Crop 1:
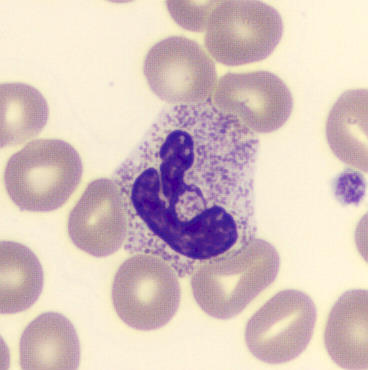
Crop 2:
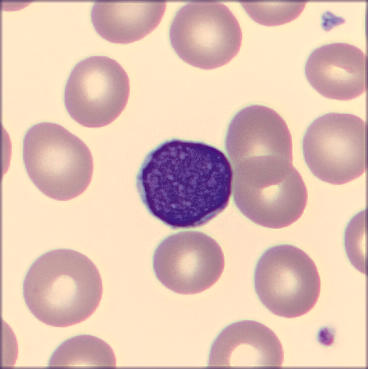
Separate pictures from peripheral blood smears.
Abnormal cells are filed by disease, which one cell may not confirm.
Crop 1: neutrophil
Crop 2: follicular lymphoma cell